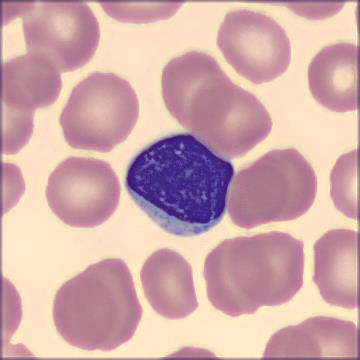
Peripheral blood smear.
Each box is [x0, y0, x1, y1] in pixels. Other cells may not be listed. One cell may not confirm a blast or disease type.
Chronic lymphocytic leukemia cell: [124, 132, 234, 237]